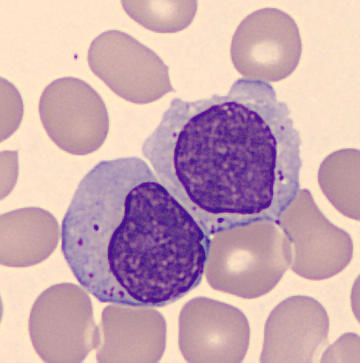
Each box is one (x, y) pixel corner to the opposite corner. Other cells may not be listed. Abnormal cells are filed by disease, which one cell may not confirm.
Stained blood film.
(57, 156) to (208, 307): large granular lymphocyte
(147, 79) to (297, 230): large granular lymphocyte